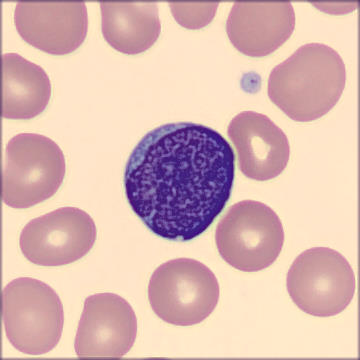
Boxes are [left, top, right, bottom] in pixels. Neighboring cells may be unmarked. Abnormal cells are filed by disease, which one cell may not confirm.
Peripheral blood smear.
[123, 119, 236, 243]: undifferentiated blast